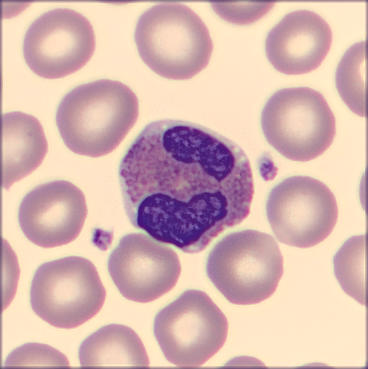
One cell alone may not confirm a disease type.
Blood smear, cell morphology.
Eosinophil.